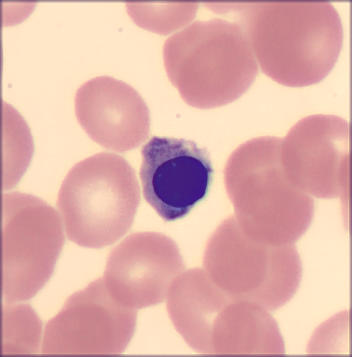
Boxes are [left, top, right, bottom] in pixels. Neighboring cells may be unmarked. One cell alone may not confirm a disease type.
Stained blood film.
Erythroblast: [140, 134, 214, 221]